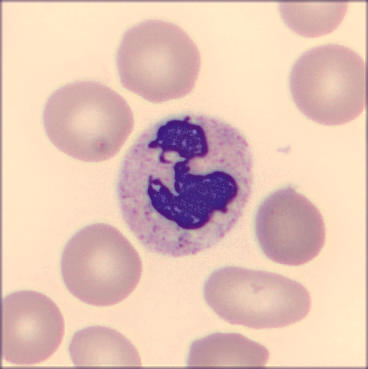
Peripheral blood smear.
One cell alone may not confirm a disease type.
Classified as a neutrophil.